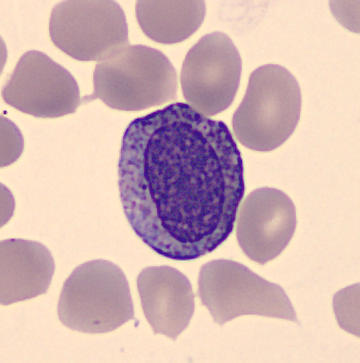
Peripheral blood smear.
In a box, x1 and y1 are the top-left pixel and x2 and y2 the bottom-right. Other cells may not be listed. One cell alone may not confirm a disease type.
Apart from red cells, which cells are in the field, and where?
Myelocyte: x1=114 y1=102 x2=248 y2=261